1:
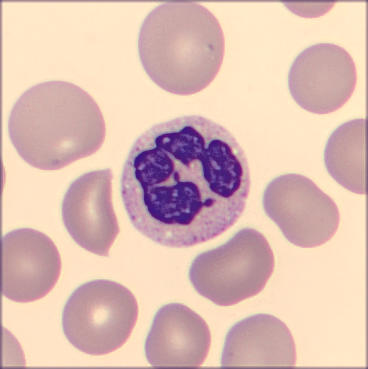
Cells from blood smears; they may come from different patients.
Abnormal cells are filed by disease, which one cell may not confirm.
Neutrophil.
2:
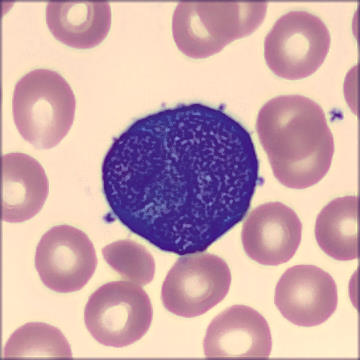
Acute promyelocytic leukemia (AML-M3) cell.
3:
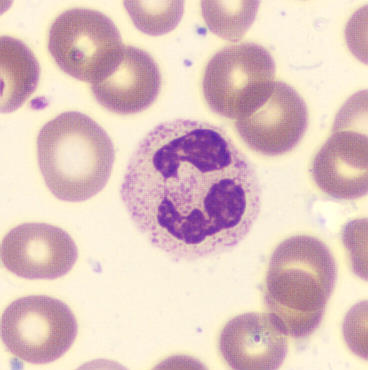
Neutrophil.
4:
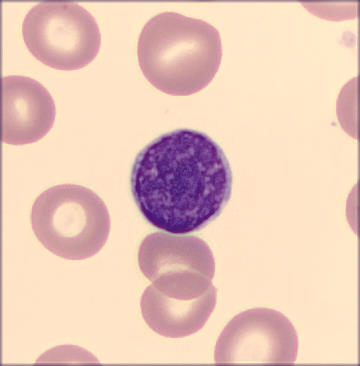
Chronic lymphocytic leukemia cell.